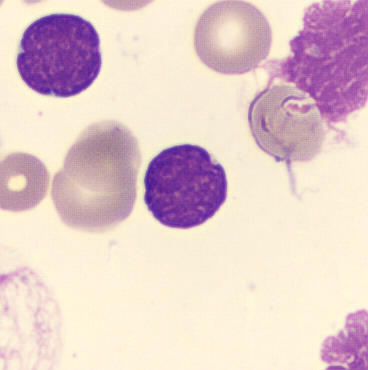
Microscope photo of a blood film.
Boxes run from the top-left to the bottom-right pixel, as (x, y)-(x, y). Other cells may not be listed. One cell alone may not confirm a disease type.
3 cells are marked: follicular lymphoma cell (2) and lysed cell (1).
Follicular lymphoma cell: (15, 9)-(104, 99)
Follicular lymphoma cell: (142, 139)-(229, 231)
Lysed cell: (272, 0)-(362, 144)